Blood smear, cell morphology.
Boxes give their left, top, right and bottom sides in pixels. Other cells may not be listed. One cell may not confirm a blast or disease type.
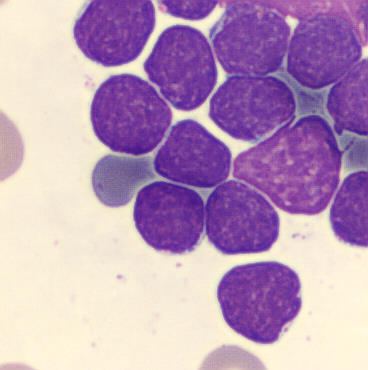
5 cells are marked: follicular lymphoma cell (5).
Follicular lymphoma cell: left=68, top=56, right=165, bottom=150
Follicular lymphoma cell: left=121, top=177, right=201, bottom=254
Follicular lymphoma cell: left=199, top=61, right=303, bottom=138
Follicular lymphoma cell: left=199, top=167, right=281, bottom=254
Follicular lymphoma cell: left=218, top=249, right=300, bottom=351